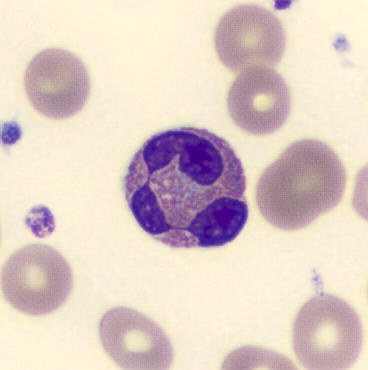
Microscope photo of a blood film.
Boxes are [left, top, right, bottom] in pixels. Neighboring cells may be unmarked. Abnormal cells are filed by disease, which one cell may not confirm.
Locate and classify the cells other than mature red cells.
Eosinophil: [121, 122, 250, 251]